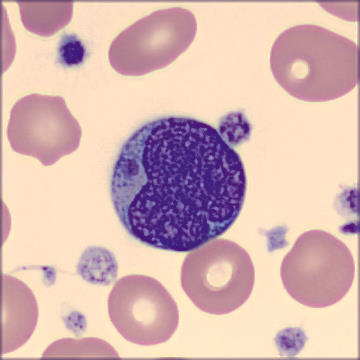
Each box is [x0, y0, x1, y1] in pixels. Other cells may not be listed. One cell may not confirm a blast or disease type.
Blood smear, cell morphology.
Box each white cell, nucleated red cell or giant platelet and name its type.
Myeloblast: [106, 115, 246, 254]